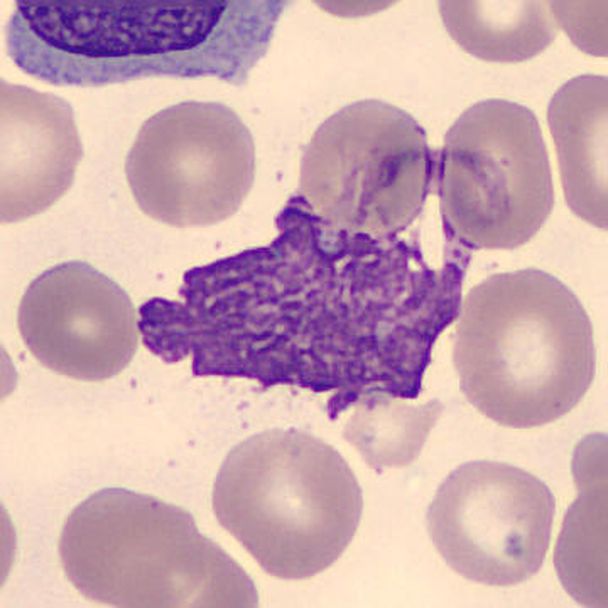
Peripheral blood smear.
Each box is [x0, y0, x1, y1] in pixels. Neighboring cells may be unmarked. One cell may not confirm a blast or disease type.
Lysed cell: [177, 197, 468, 412]